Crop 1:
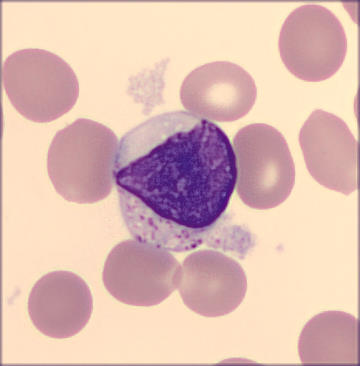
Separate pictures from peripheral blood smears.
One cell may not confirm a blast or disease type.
Large granular lymphocyte.
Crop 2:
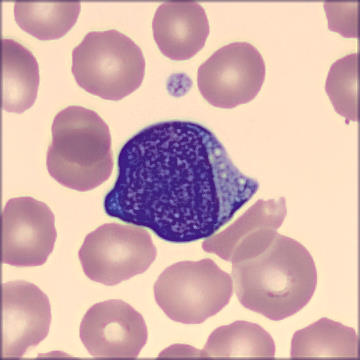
Lymphoblast.
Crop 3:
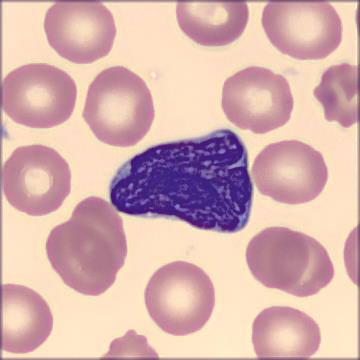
Undifferentiated blast.
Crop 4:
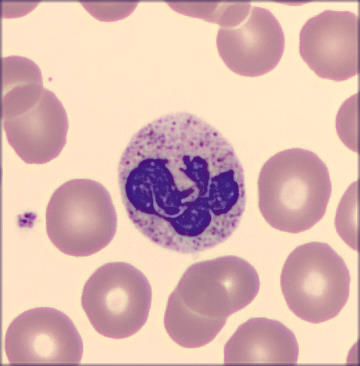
Neutrophil.
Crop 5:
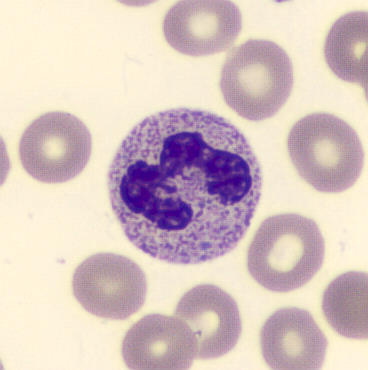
Neutrophil.
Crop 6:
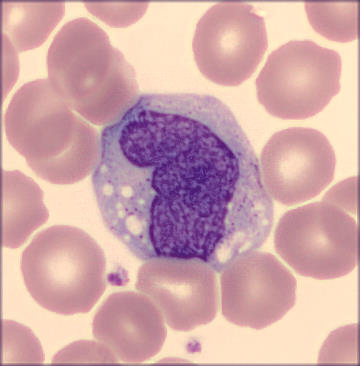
Monocyte.